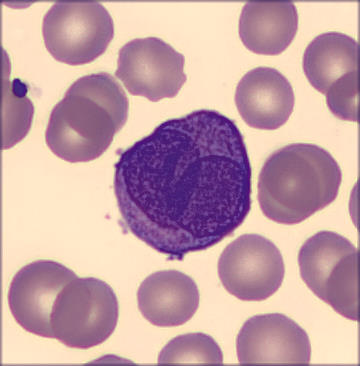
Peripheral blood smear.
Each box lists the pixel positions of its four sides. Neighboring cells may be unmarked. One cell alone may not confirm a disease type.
left=112, top=107, right=254, bottom=259: acute promyelocytic leukemia (AML-M3) cell